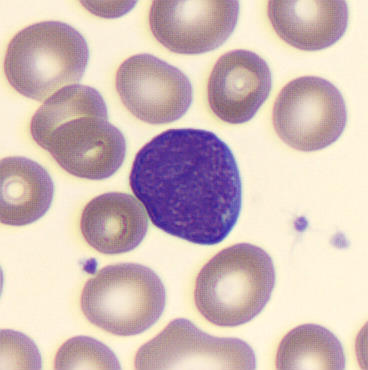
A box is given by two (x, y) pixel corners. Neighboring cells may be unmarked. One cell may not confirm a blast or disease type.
Peripheral blood smear.
Lymphoblast: (128, 123)-(247, 247)